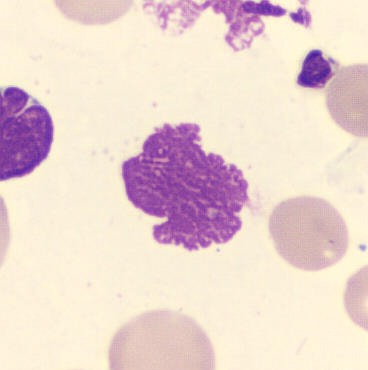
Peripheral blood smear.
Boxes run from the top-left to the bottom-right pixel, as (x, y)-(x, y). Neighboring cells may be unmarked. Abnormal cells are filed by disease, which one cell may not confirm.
Lysed cell: (120, 120)-(252, 252)